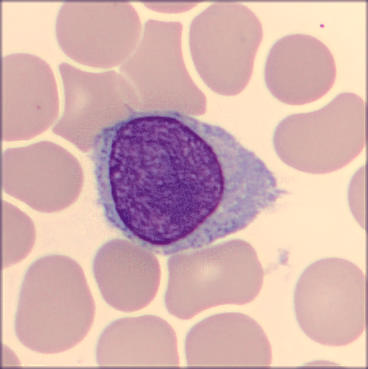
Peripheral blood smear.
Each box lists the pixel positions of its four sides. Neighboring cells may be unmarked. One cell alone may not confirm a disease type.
left=91, top=109, right=274, bottom=256: marginal zone lymphoma cell